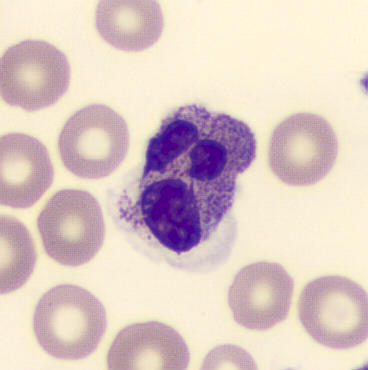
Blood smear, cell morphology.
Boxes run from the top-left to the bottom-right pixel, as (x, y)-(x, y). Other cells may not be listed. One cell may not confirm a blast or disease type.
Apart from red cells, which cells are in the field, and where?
Neutrophil: (113, 100)-(258, 275)